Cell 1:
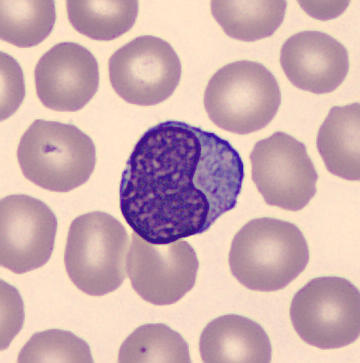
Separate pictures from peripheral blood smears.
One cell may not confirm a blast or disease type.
Hyperbasophilic/activated lymphocyte.
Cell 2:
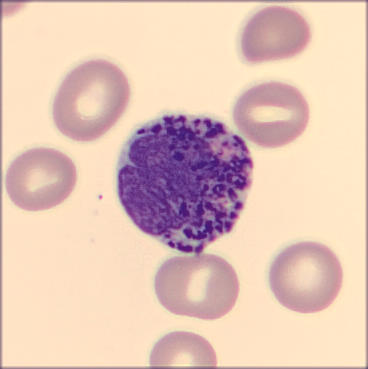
Basophil.
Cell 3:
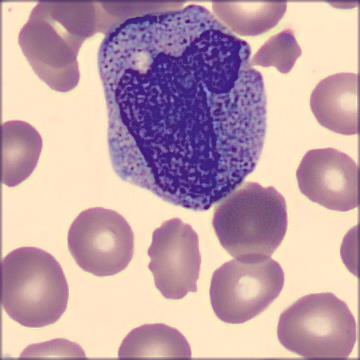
Acute promyelocytic leukemia (AML-M3) cell.
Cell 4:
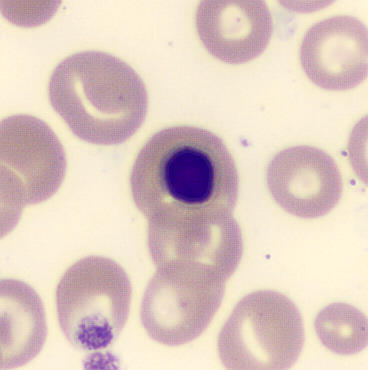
Erythroblast.
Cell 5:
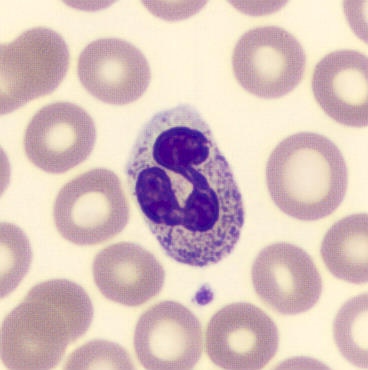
Neutrophil.
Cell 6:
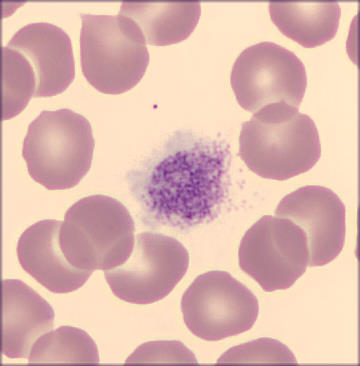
Giant platelet.
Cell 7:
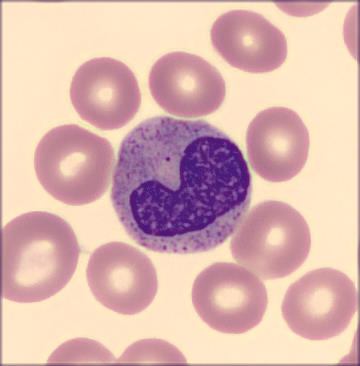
Metamyelocyte.
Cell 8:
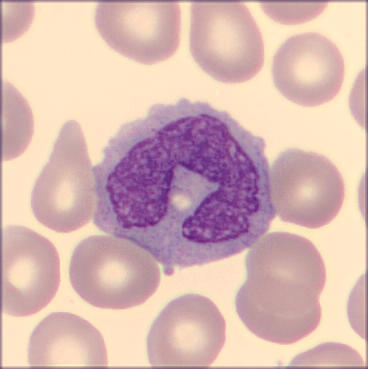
Monocyte.